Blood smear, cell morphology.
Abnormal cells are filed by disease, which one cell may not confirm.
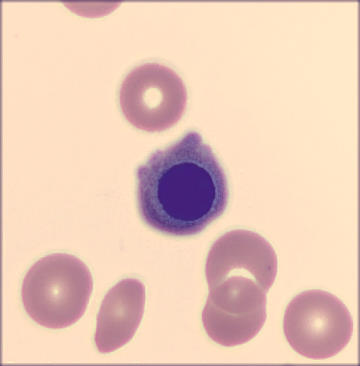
Erythroblast.